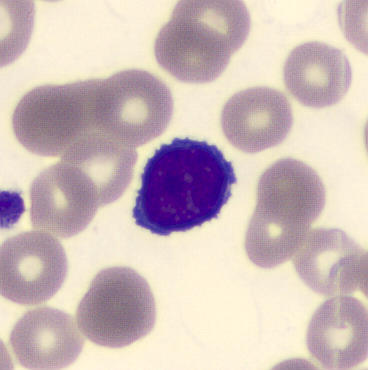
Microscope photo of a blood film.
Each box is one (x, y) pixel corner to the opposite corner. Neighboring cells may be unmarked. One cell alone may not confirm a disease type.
(131, 134) to (238, 236): lymphocyte